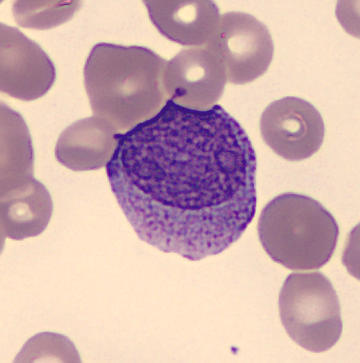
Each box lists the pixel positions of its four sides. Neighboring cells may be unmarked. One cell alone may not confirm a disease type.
Microscope photo of a blood film.
Acute promyelocytic leukemia (AML-M3) cell: left=104, top=96, right=260, bottom=262